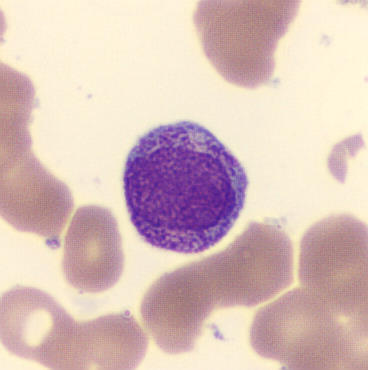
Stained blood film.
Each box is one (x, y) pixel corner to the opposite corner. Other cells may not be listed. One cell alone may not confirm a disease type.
(120, 118) to (252, 257): acute promyelocytic leukemia (AML-M3) cell